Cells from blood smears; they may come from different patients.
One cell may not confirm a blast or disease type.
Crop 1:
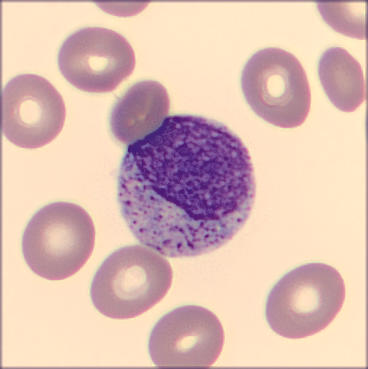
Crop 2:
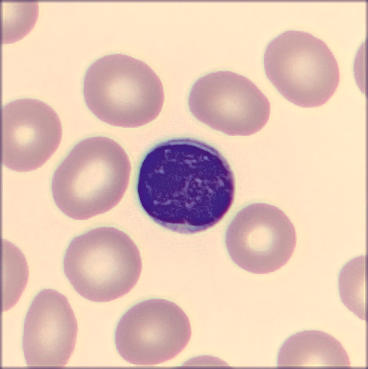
Crop 1: myelocyte
Crop 2: chronic lymphocytic leukemia cell